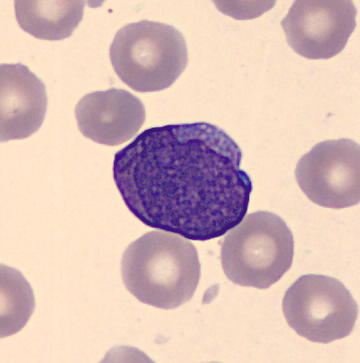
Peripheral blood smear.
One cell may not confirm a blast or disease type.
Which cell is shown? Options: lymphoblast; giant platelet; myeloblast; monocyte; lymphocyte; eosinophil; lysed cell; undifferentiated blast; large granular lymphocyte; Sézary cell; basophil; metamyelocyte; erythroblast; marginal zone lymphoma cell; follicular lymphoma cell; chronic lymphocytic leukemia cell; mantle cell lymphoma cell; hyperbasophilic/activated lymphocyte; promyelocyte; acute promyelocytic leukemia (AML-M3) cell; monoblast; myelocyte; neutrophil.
The cell is an acute promyelocytic leukemia (AML-M3) cell.